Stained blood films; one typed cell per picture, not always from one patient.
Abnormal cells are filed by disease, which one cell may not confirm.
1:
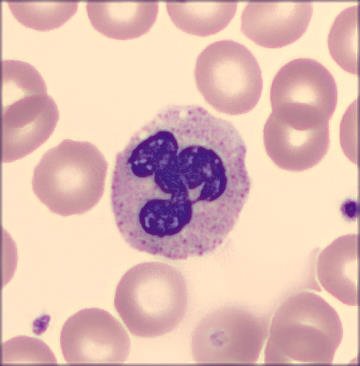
Neutrophil.
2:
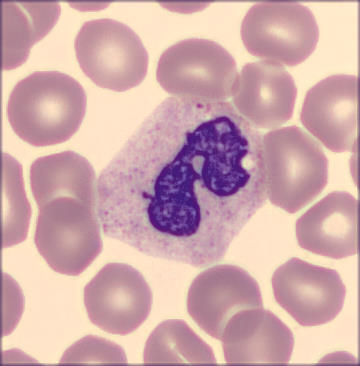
Neutrophil.
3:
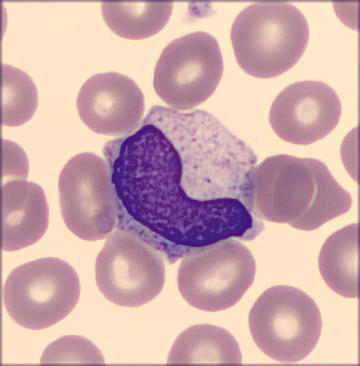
Metamyelocyte.